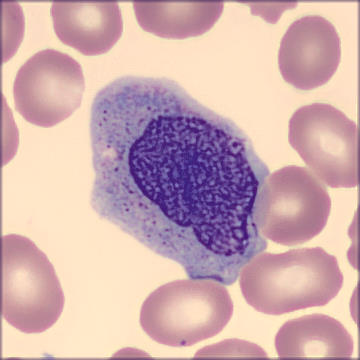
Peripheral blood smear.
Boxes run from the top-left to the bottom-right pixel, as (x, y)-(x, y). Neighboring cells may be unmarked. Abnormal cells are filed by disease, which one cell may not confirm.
Monocyte: (87, 73)-(267, 285)